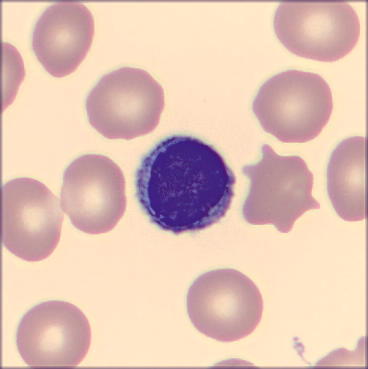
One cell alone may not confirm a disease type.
Microscope photo of a blood film.
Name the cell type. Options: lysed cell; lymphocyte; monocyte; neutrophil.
This is a lymphocyte.